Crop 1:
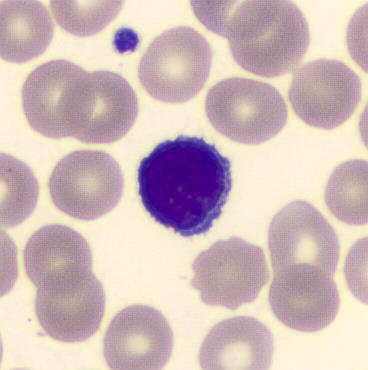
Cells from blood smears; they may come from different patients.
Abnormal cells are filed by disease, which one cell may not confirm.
Lymphocyte.
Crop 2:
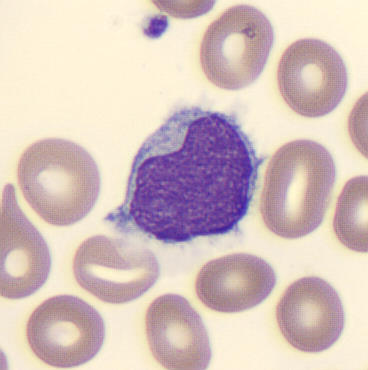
Mantle cell lymphoma cell.
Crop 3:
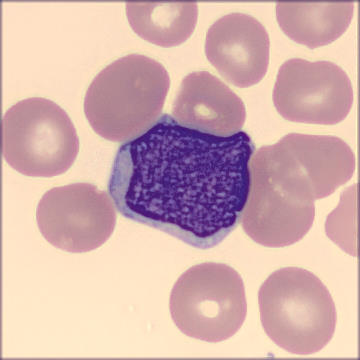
Undifferentiated blast.